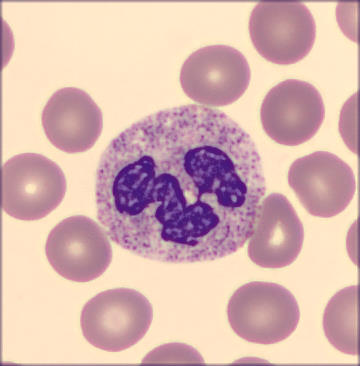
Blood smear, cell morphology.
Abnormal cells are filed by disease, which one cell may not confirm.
Neutrophil.